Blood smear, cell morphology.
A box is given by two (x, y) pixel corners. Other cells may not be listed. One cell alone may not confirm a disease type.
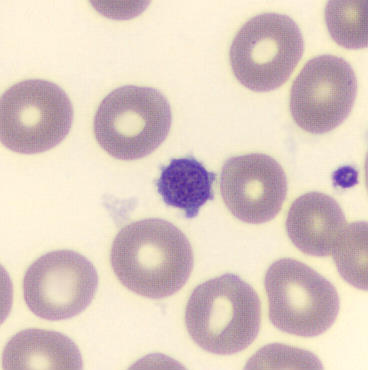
Giant platelet: (152, 155)-(215, 219)